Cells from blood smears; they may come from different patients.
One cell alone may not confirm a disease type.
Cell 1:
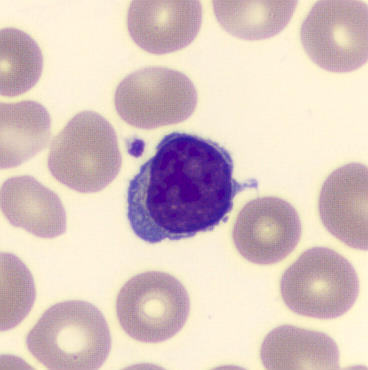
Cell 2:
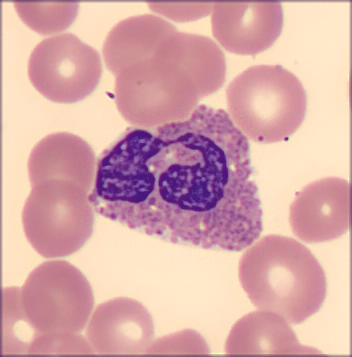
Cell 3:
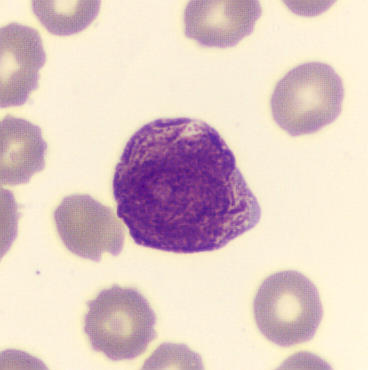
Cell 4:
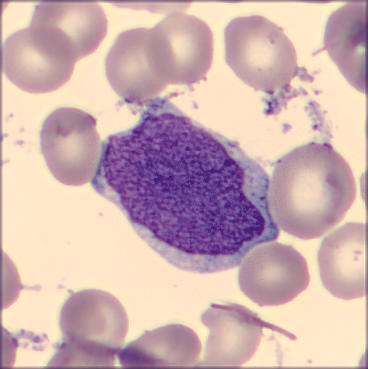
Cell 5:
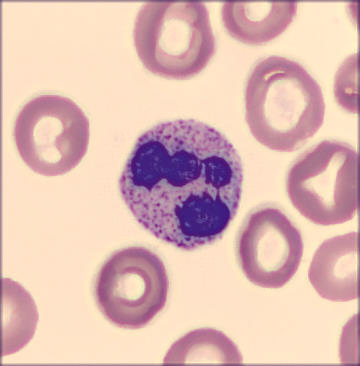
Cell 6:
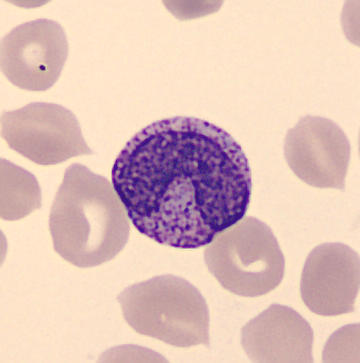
Cell 1: lymphocyte
Cell 2: eosinophil
Cell 3: acute promyelocytic leukemia (AML-M3) cell
Cell 4: acute promyelocytic leukemia (AML-M3) cell
Cell 5: neutrophil
Cell 6: metamyelocyte